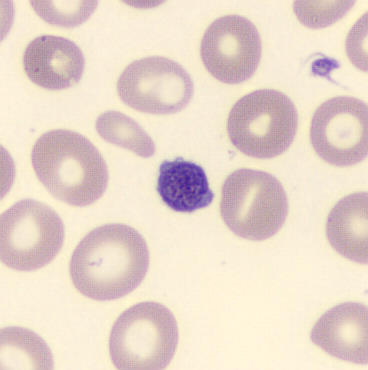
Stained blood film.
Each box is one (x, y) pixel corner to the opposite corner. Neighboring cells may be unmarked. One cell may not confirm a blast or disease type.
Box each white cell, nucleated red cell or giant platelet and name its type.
Giant platelet: (155, 156) to (215, 212)